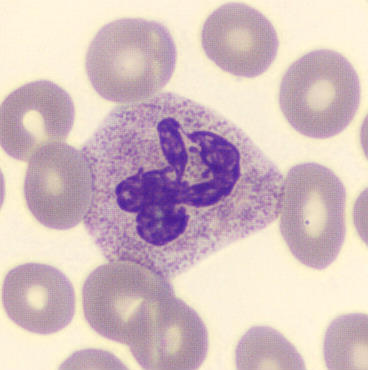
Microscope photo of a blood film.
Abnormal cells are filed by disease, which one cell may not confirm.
The cell is a neutrophil.